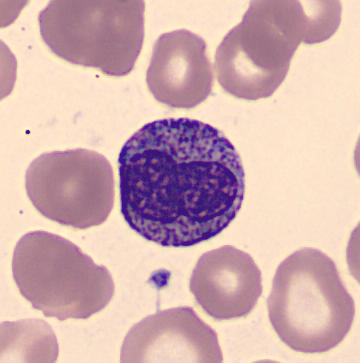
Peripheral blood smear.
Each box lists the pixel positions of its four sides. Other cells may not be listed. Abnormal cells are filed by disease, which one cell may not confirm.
Myelocyte: left=115, top=115, right=249, bottom=250